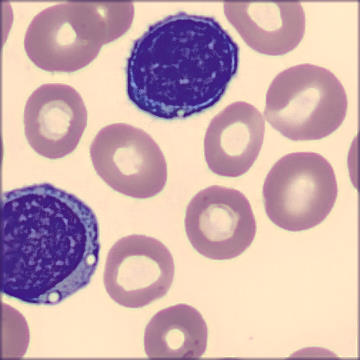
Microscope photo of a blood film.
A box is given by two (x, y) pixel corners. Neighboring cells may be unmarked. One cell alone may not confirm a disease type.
Lymphocyte: (124, 8)-(240, 121)